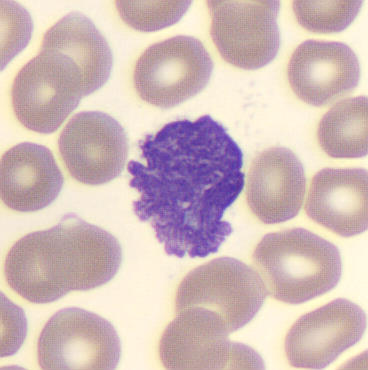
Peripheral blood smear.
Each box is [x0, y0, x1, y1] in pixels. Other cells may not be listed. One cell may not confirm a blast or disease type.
[126, 111, 249, 261]: lysed cell